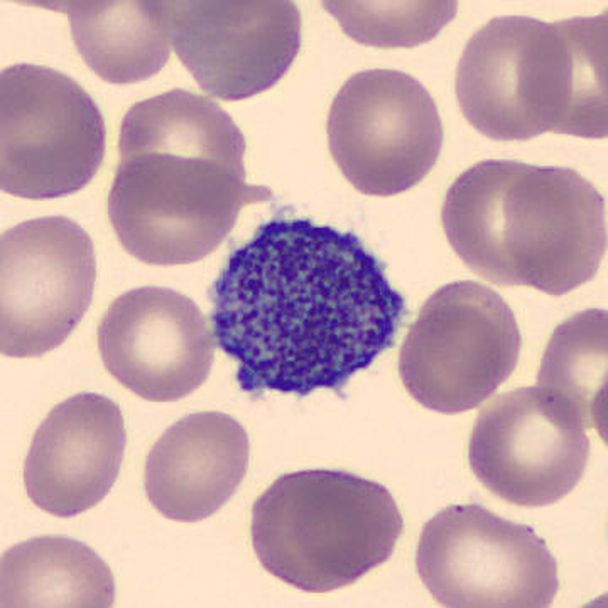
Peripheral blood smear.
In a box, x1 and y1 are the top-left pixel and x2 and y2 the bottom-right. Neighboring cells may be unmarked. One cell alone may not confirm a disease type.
x1=208 y1=210 x2=406 y2=399: giant platelet